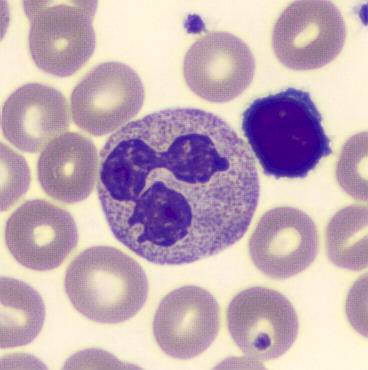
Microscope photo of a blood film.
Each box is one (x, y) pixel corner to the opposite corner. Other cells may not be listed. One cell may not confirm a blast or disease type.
Neutrophil: (96, 103) to (262, 269)